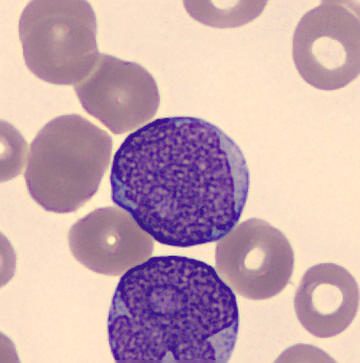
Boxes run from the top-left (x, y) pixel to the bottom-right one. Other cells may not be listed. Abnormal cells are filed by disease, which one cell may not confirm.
Peripheral blood smear.
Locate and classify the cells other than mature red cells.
Lymphoblast: (98, 271) to (242, 363)
Myeloblast: (108, 115) to (250, 249)